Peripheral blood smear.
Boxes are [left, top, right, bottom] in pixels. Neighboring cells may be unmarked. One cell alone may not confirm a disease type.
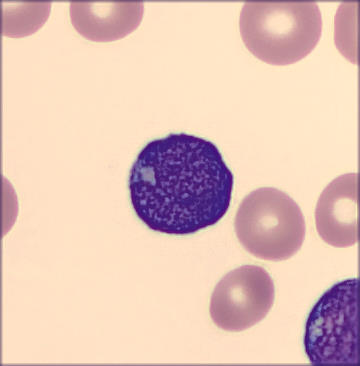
Lymphoblast: [125, 130, 234, 236]